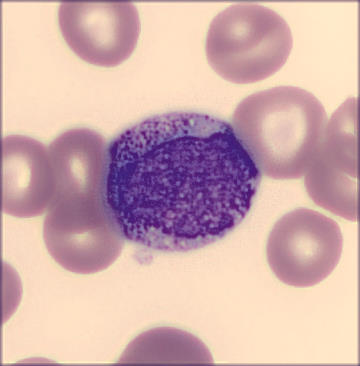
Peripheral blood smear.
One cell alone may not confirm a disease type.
Myelocyte.